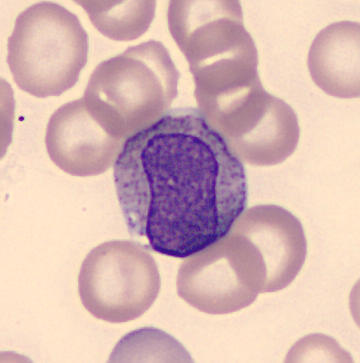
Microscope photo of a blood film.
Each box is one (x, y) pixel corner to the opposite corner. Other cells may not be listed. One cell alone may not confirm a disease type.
(110, 113) to (248, 259): metamyelocyte